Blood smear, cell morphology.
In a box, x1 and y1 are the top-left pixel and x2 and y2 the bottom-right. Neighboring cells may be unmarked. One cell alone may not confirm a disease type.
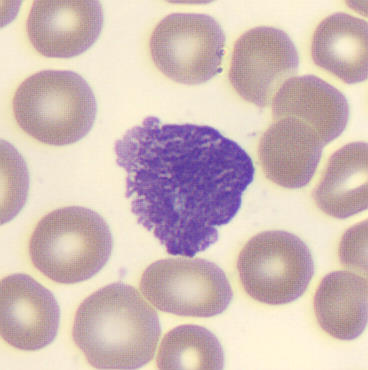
x1=113 y1=113 x2=256 y2=259: lysed cell